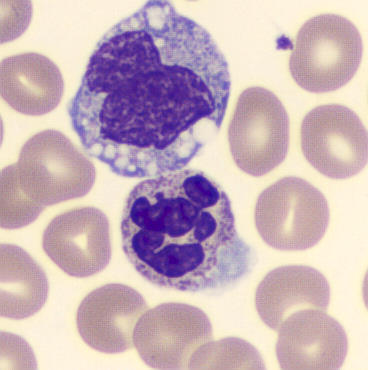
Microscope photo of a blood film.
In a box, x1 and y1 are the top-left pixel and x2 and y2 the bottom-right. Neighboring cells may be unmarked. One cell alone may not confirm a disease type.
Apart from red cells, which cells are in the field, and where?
Monocyte: x1=68 y1=1 x2=234 y2=181
Neutrophil: x1=119 y1=166 x2=250 y2=296